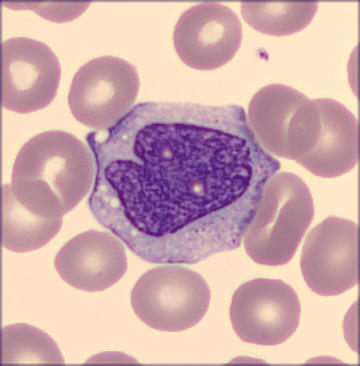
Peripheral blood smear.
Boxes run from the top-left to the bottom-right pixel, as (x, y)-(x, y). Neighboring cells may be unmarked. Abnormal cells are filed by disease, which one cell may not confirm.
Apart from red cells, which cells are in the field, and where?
Monocyte: (86, 97)-(278, 266)